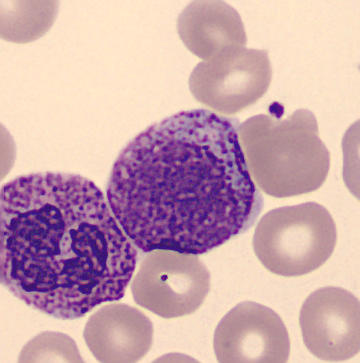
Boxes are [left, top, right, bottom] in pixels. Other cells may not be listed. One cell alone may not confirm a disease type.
Microscope photo of a blood film.
[105, 108, 259, 256]: myelocyte